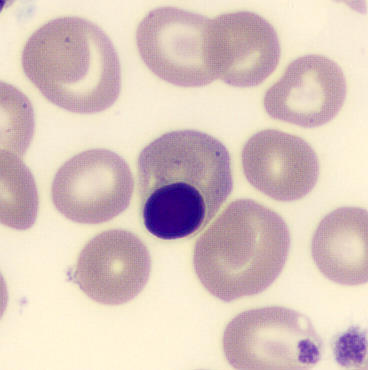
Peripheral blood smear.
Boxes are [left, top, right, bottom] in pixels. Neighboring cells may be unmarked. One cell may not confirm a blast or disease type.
[137, 127, 233, 239]: erythroblast